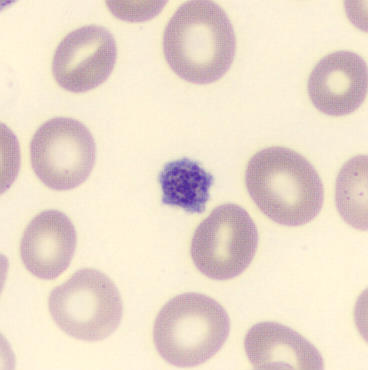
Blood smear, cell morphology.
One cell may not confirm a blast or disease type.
This is a giant platelet.